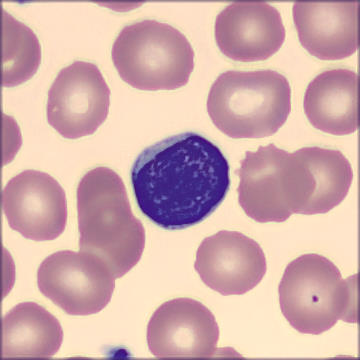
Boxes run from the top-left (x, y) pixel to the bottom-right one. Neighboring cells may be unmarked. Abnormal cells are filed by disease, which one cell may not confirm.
Blood smear, cell morphology.
Chronic lymphocytic leukemia cell: (129, 130) to (231, 230)